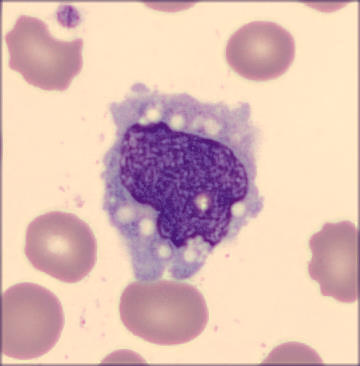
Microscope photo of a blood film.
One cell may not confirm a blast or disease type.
Cell type: monocyte.